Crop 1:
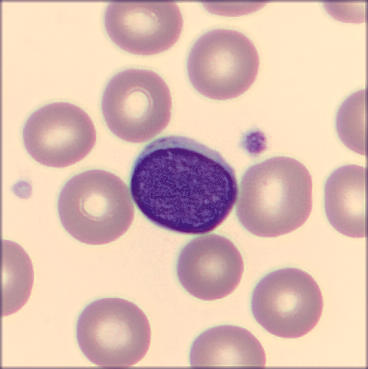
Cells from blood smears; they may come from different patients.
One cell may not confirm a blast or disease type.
Follicular lymphoma cell.
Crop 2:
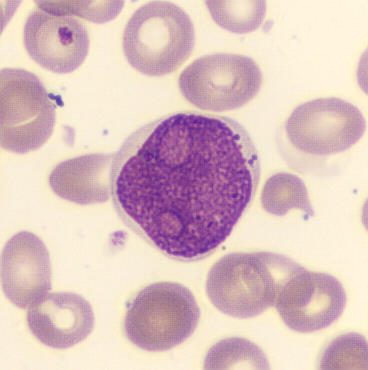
Lymphoblast.
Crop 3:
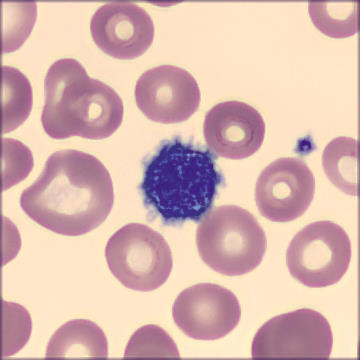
Giant platelet.
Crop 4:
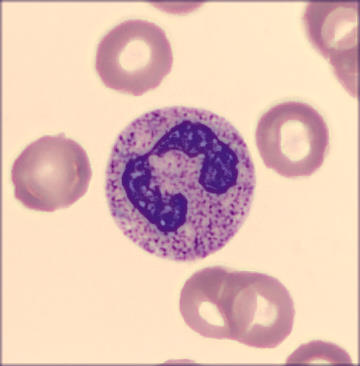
Neutrophil.
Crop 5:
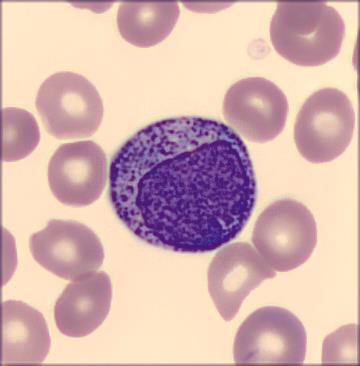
Myelocyte.
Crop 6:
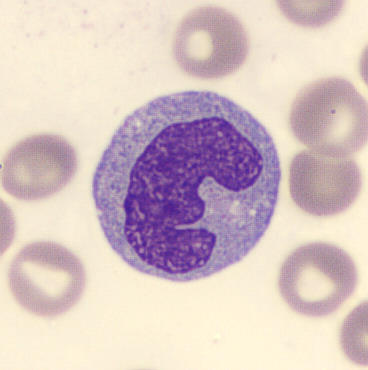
Monocyte.
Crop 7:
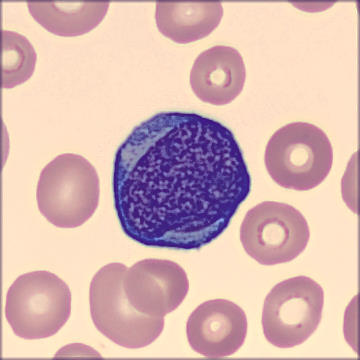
Lymphoblast.
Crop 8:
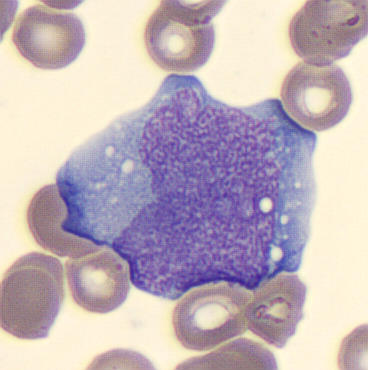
Monoblast.